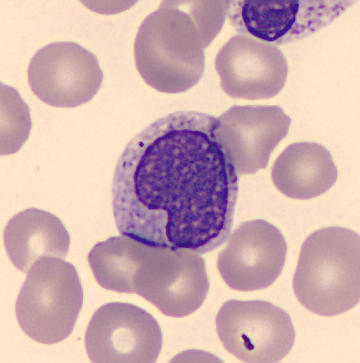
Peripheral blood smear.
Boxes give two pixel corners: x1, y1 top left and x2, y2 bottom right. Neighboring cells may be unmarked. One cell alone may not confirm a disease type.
Myelocyte: x1=108 y1=108 x2=240 y2=255